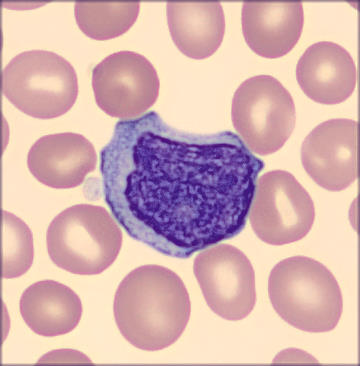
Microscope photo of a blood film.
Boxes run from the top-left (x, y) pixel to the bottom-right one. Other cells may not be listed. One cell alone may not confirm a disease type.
Chronic lymphocytic leukemia cell: (99, 110) to (262, 258)